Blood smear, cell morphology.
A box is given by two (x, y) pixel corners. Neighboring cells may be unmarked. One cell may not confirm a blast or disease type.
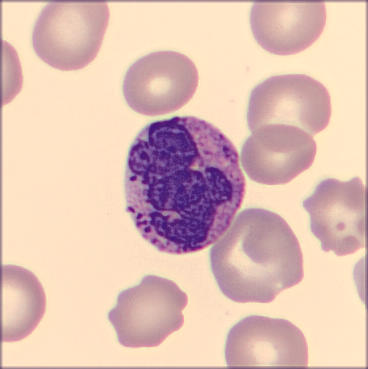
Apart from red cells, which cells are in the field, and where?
Basophil: (122, 116)-(246, 256)